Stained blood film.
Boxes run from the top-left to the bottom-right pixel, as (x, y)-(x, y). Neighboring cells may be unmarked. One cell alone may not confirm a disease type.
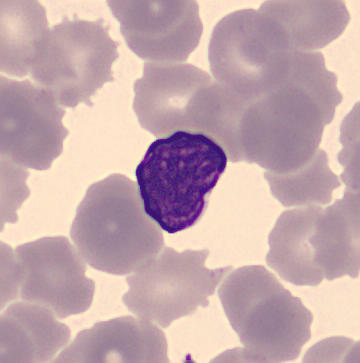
Follicular lymphoma cell: (133, 129)-(227, 233)